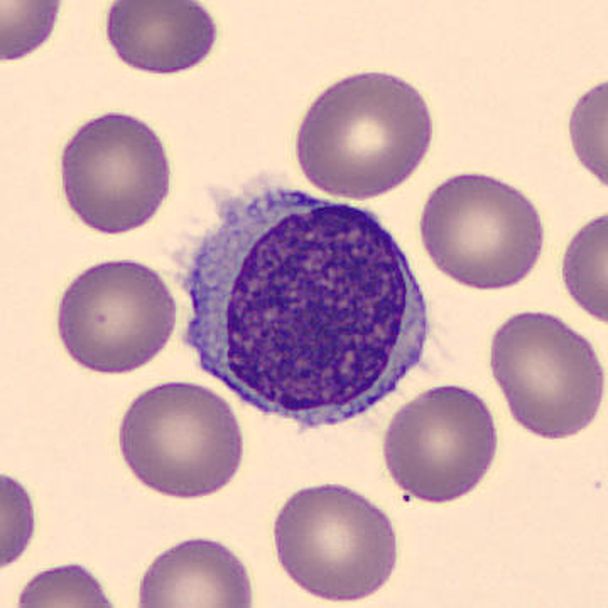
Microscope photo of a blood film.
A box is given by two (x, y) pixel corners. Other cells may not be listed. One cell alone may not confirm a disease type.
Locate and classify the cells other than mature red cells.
Marginal zone lymphoma cell: (183, 181)-(431, 430)